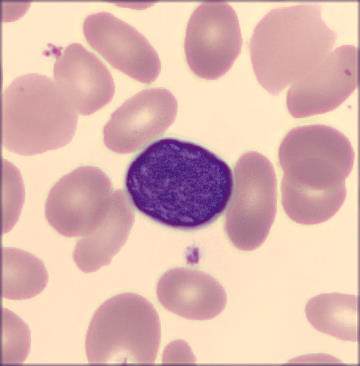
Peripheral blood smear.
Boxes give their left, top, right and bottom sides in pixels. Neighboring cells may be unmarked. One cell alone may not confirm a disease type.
Lymphoblast: left=123, top=134, right=234, bottom=230